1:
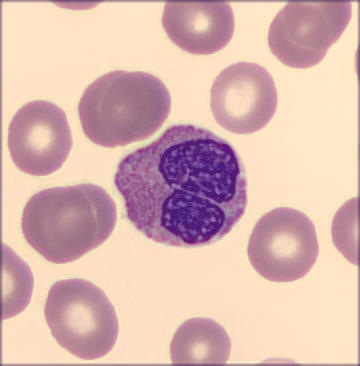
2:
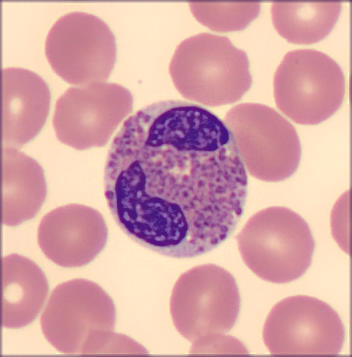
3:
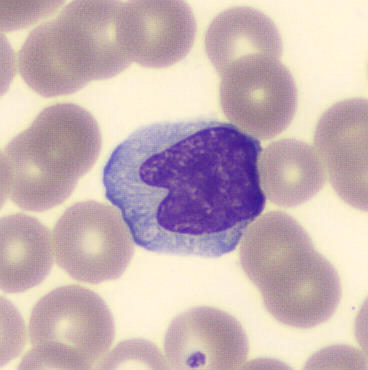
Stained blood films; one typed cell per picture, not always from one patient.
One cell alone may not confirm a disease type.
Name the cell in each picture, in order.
1: eosinophil
2: eosinophil
3: hyperbasophilic/activated lymphocyte